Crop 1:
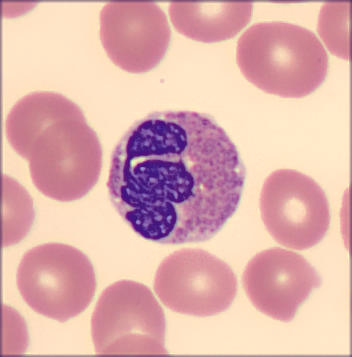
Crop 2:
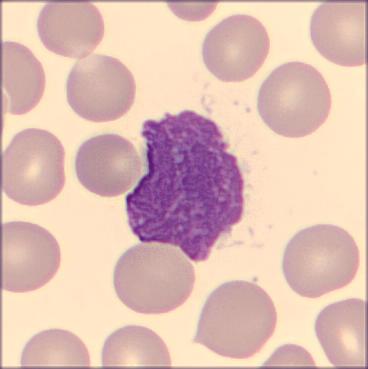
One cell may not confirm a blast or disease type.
Separate pictures from peripheral blood smears.
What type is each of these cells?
Crop 1: eosinophil
Crop 2: lysed cell